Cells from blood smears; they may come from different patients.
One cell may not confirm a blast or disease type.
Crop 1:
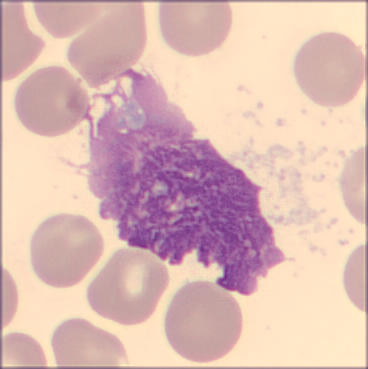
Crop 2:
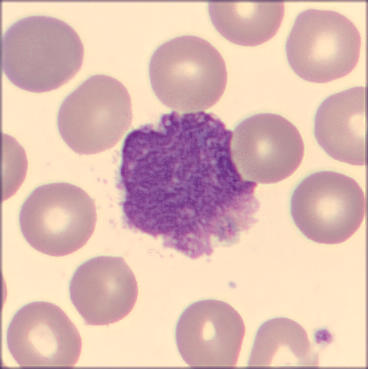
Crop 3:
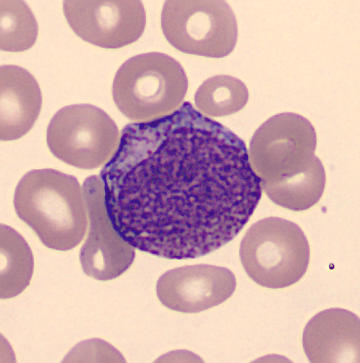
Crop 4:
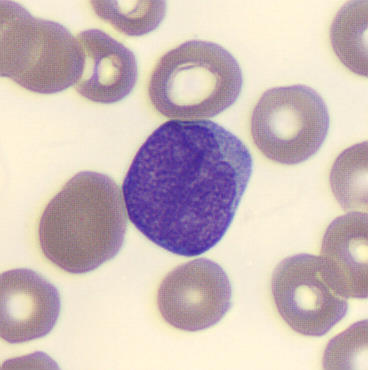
Crop 1: lysed cell
Crop 2: lysed cell
Crop 3: promyelocyte
Crop 4: myeloblast